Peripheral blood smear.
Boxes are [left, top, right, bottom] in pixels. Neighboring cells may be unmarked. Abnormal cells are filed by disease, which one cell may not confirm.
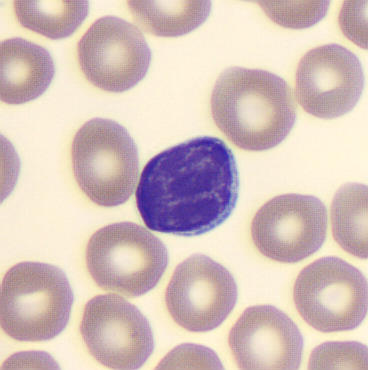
Chronic lymphocytic leukemia cell: [134, 133, 243, 240]